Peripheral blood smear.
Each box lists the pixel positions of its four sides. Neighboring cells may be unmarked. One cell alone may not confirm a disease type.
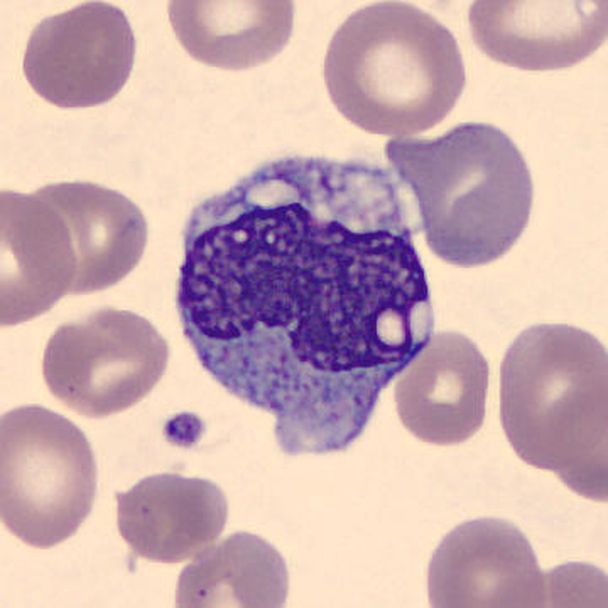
Monocyte: left=172, top=151, right=436, bottom=458